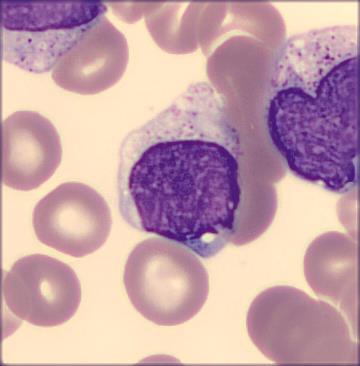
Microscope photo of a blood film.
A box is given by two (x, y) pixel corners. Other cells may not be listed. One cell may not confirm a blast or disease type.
Large granular lymphocyte: (115, 84)-(269, 259)
Large granular lymphocyte: (256, 27)-(360, 190)